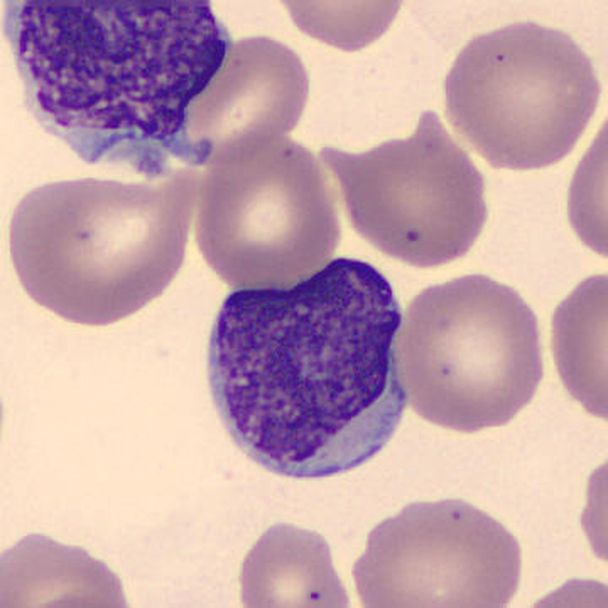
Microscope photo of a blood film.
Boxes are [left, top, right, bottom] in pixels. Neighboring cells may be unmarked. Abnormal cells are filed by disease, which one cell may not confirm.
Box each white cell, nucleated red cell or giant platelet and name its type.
Monocyte: [14, 0, 250, 184]
Undifferentiated blast: [205, 255, 410, 483]